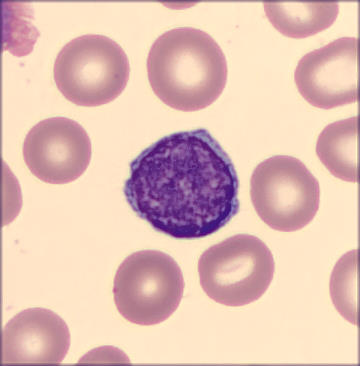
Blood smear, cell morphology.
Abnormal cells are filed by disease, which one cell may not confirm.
Chronic lymphocytic leukemia cell.